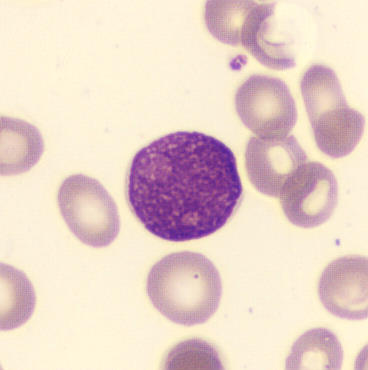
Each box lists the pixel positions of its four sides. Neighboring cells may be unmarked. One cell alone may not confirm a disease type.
Blood smear, cell morphology.
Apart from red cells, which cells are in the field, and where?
Lymphoblast: left=125, top=127, right=243, bottom=244